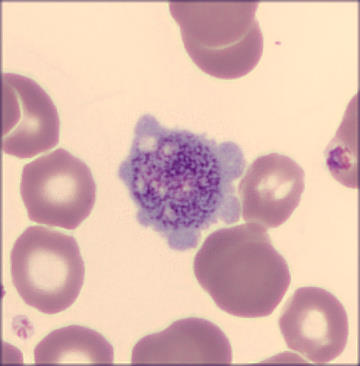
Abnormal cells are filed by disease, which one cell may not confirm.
Microscope photo of a blood film.
Cell type: giant platelet.